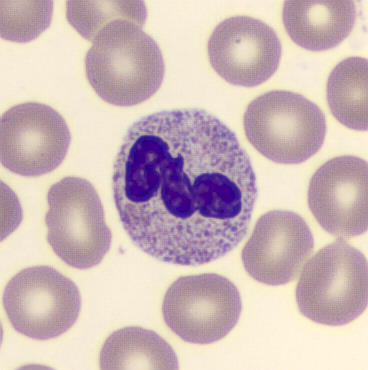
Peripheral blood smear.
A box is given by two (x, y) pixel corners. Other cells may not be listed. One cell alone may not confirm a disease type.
Neutrophil: (110, 106)-(260, 268)